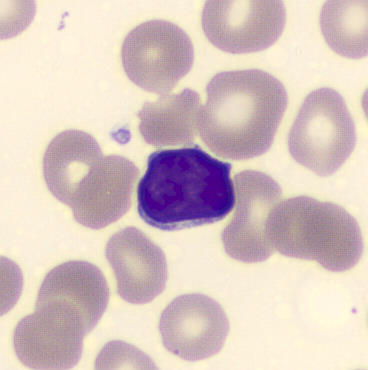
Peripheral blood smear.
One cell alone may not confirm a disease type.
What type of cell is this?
Chronic lymphocytic leukemia cell.